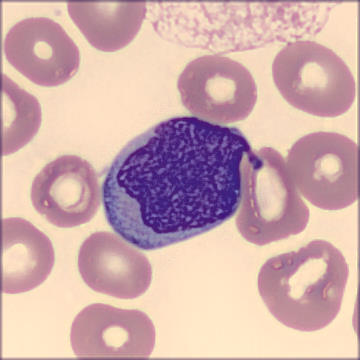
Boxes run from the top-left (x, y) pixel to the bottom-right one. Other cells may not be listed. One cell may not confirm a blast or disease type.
Blood smear, cell morphology.
Undifferentiated blast: (100, 115) to (253, 252)